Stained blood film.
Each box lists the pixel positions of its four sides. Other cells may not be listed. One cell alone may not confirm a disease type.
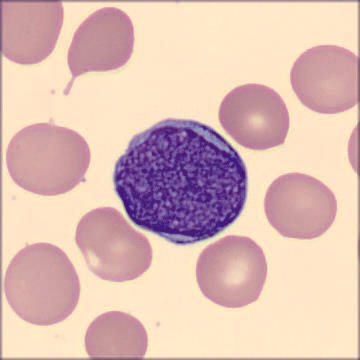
left=112, top=115, right=250, bottom=247: undifferentiated blast